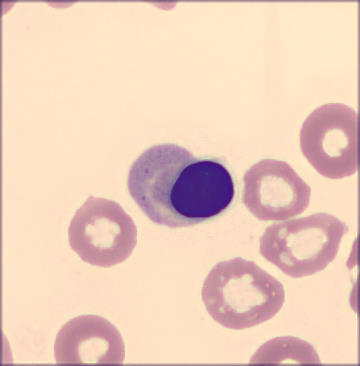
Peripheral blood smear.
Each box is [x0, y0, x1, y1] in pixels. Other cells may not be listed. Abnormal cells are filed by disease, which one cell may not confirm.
[123, 141, 232, 229]: erythroblast